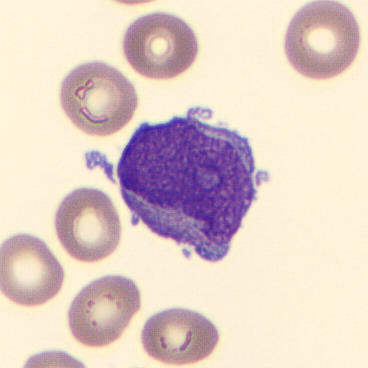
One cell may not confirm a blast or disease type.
Stained blood film.
This is an acute promyelocytic leukemia (AML-M3) cell.